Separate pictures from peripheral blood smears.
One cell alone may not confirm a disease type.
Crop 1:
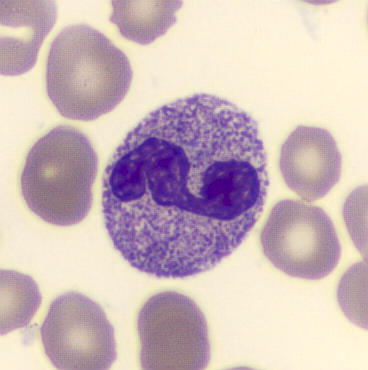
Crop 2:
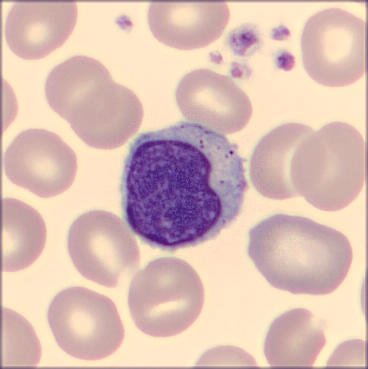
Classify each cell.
Crop 1: neutrophil
Crop 2: large granular lymphocyte